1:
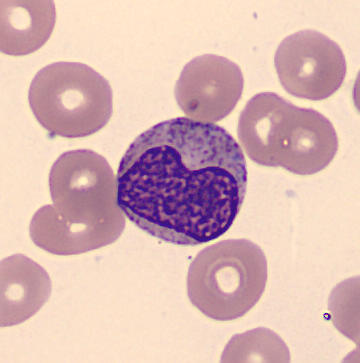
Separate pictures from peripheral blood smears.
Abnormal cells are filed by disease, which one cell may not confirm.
Metamyelocyte.
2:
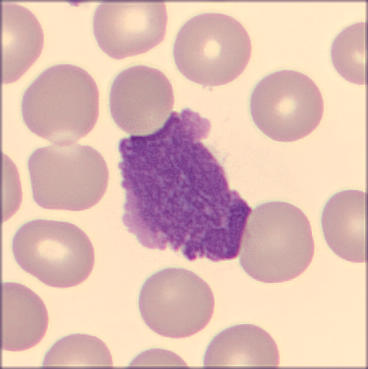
Lysed cell.
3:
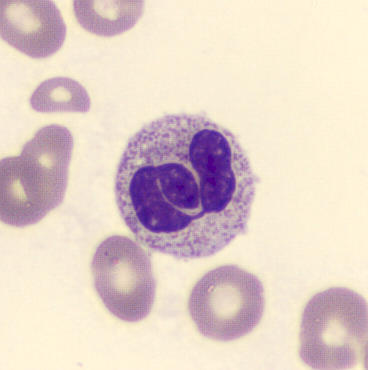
Neutrophil.
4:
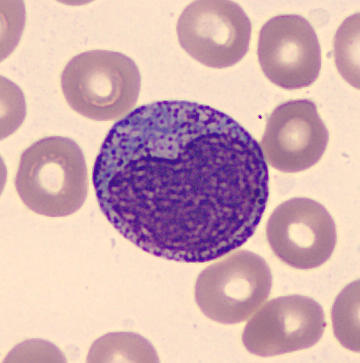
Promyelocyte.